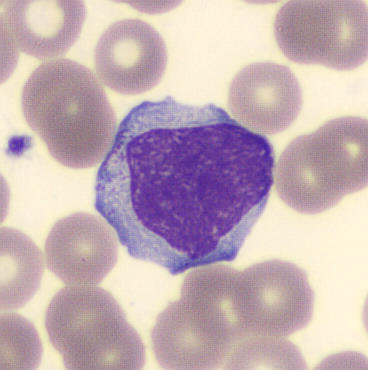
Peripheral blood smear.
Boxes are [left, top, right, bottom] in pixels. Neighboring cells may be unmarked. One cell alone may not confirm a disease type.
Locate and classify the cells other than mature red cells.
Hyperbasophilic/activated lymphocyte: [91, 94, 278, 277]